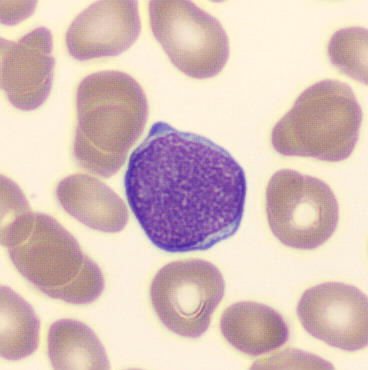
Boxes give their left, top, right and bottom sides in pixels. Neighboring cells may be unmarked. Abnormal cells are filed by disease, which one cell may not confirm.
Stained blood film.
Myeloblast: left=122, top=120, right=250, bottom=257